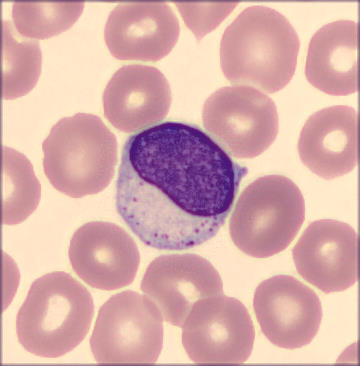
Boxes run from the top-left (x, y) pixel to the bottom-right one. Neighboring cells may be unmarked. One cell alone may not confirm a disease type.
Peripheral blood smear.
(112, 120) to (239, 252): large granular lymphocyte